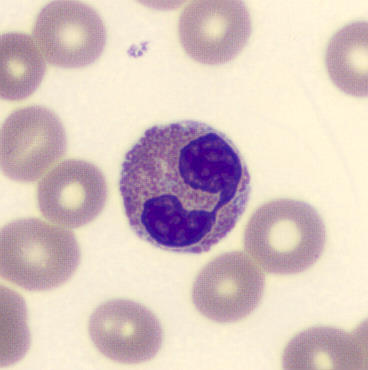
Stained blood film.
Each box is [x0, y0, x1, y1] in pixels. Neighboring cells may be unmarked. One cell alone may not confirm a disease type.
Eosinophil: [114, 117, 253, 258]